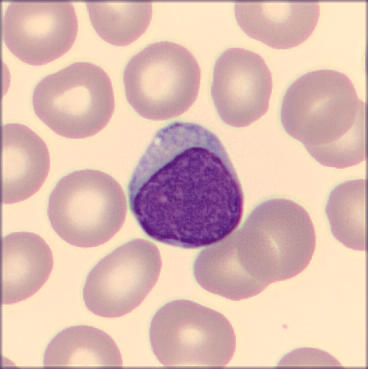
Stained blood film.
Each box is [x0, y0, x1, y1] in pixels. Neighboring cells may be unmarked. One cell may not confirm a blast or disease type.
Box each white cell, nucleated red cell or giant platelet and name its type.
Lymphocyte: [127, 121, 244, 249]